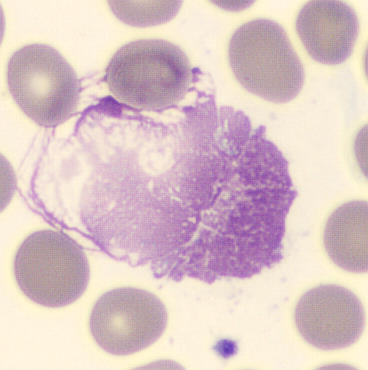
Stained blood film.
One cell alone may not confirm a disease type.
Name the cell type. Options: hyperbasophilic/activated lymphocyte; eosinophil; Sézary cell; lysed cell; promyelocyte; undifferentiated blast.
This is a lysed cell.